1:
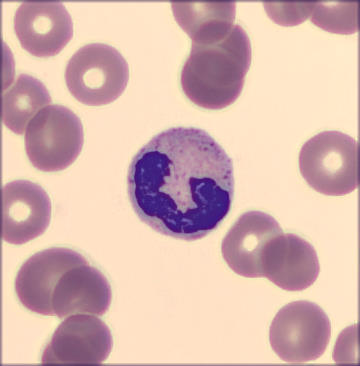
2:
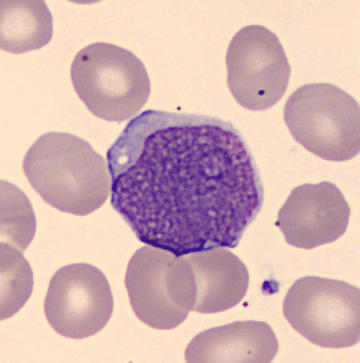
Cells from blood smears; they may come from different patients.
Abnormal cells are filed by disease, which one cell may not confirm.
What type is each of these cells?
1: neutrophil
2: mantle cell lymphoma cell